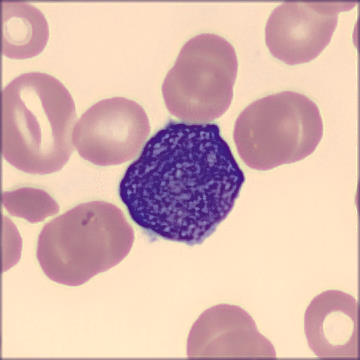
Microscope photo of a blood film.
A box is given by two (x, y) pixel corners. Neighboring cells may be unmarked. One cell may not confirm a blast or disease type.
(119, 119)-(246, 246): undifferentiated blast